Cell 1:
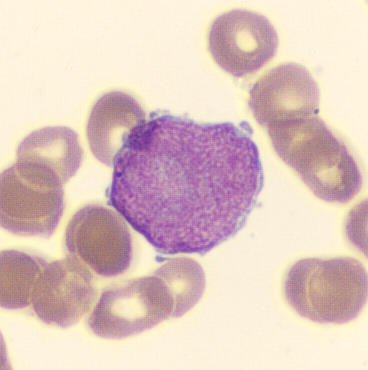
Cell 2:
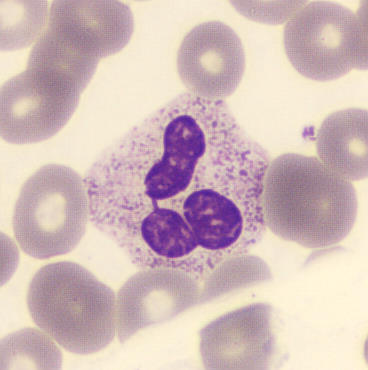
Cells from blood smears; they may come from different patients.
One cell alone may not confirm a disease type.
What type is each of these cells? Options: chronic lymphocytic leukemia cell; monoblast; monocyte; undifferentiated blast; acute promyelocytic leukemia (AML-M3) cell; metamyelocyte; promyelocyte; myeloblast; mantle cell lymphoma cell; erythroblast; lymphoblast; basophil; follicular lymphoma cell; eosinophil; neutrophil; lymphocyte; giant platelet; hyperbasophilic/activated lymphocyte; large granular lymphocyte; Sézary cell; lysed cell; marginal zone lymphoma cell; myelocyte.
Cell 1: acute promyelocytic leukemia (AML-M3) cell
Cell 2: neutrophil